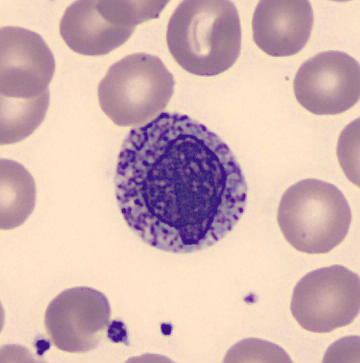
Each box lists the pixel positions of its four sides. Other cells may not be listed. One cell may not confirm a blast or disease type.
Microscope photo of a blood film.
Myelocyte: left=110, top=110, right=248, bottom=256